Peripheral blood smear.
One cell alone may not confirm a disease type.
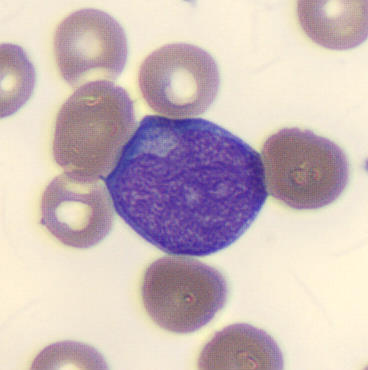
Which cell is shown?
The cell is a myeloblast.